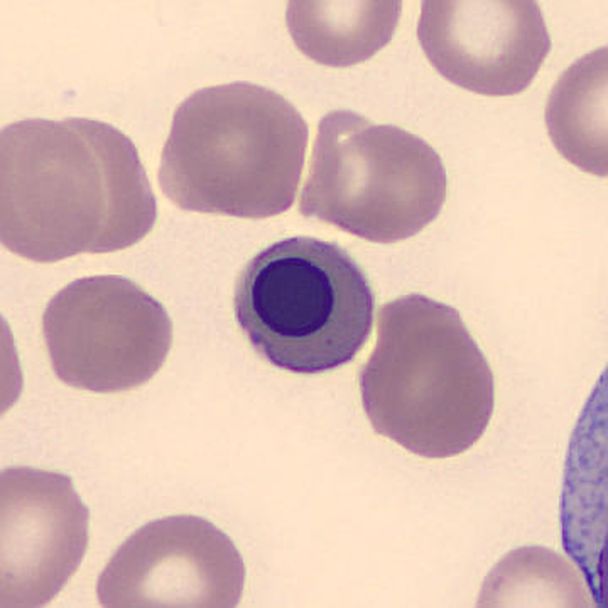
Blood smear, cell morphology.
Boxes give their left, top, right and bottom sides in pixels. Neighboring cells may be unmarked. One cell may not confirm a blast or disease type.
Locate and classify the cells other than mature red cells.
Erythroblast: left=231, top=234, right=373, bottom=374